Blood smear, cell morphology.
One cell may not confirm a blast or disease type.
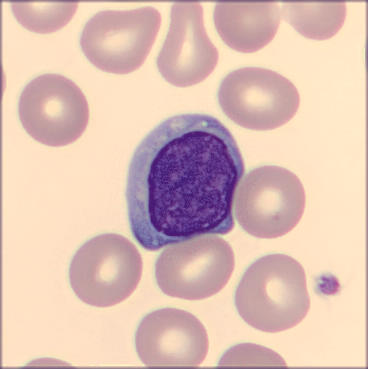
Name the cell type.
Lymphocyte.